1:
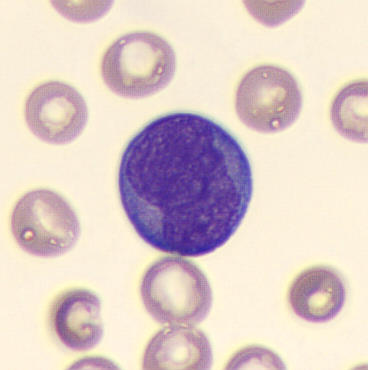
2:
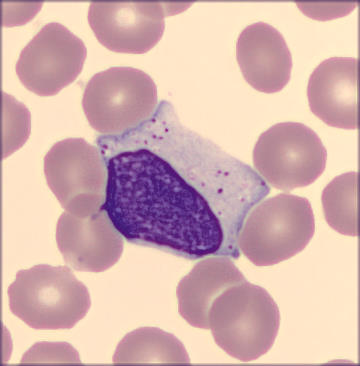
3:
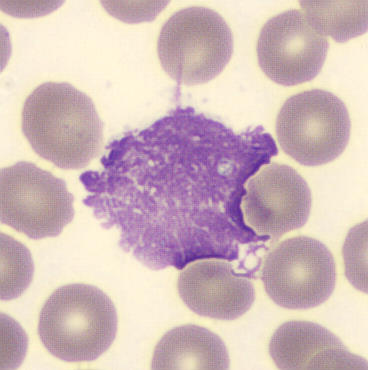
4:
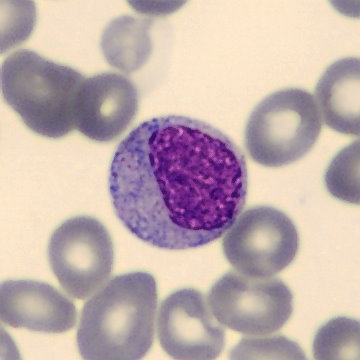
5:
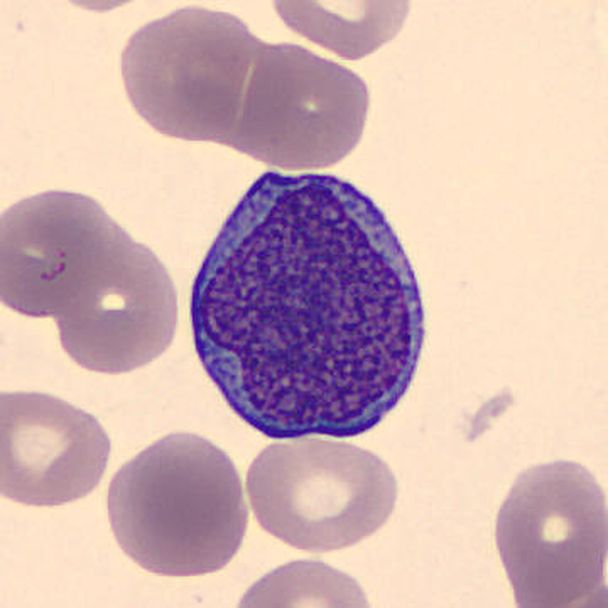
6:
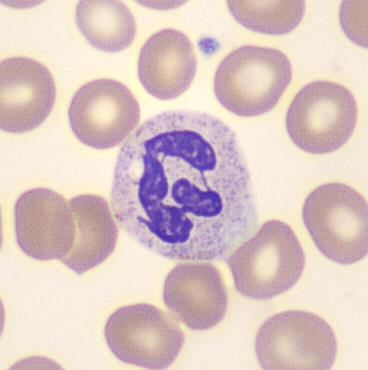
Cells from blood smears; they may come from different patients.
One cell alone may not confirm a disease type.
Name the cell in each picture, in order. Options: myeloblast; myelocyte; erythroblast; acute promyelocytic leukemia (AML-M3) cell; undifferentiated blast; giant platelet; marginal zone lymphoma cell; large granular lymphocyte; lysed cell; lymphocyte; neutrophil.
1: acute promyelocytic leukemia (AML-M3) cell
2: large granular lymphocyte
3: lysed cell
4: myelocyte
5: myeloblast
6: neutrophil